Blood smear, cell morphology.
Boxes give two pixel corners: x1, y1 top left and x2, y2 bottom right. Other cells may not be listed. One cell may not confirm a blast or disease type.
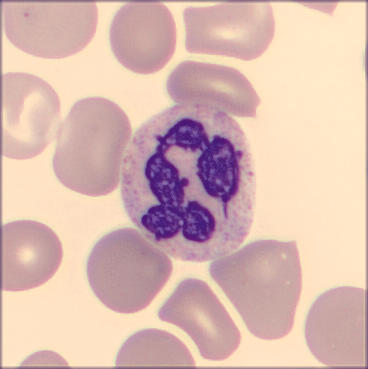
Neutrophil: x1=119 y1=100 x2=258 y2=263